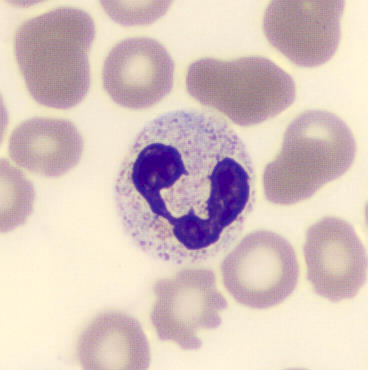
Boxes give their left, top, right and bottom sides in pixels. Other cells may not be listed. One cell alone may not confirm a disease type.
Microscope photo of a blood film.
Neutrophil: left=112, top=108, right=256, bottom=266